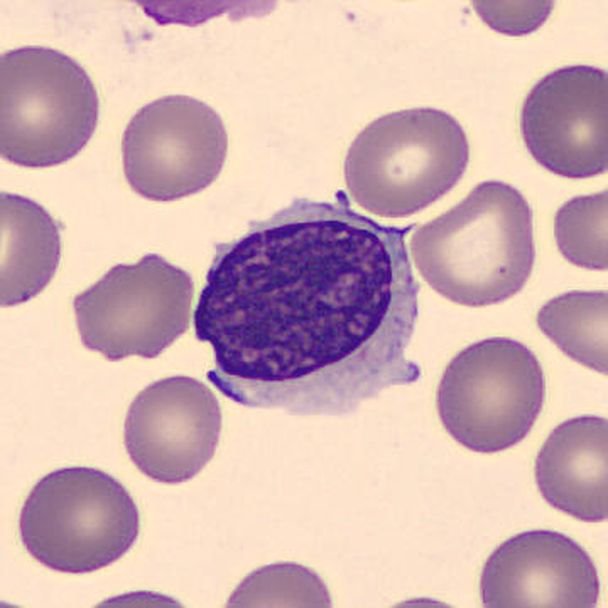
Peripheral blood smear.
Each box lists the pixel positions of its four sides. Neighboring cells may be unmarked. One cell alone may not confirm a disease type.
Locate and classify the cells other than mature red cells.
Marginal zone lymphoma cell: left=193, top=192, right=424, bottom=422